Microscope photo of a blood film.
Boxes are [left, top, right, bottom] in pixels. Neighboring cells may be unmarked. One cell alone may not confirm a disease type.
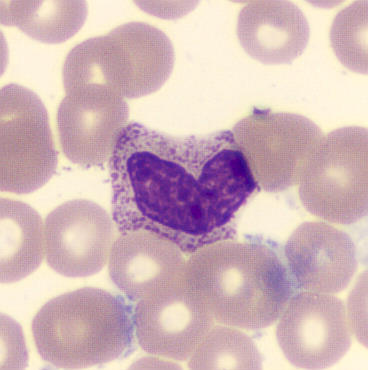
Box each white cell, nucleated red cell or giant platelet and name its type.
Metamyelocyte: [106, 121, 257, 255]